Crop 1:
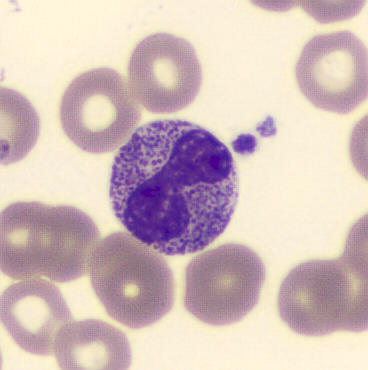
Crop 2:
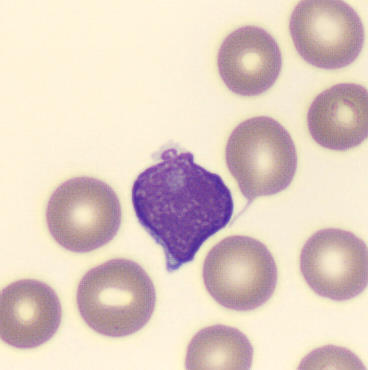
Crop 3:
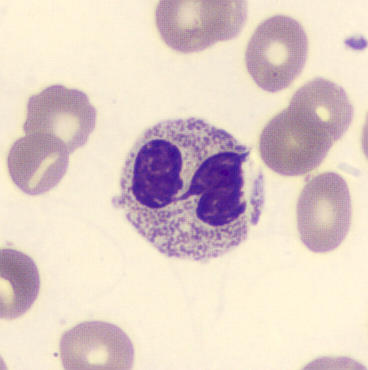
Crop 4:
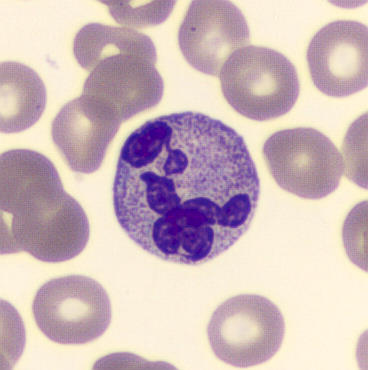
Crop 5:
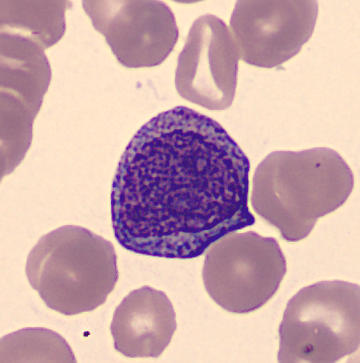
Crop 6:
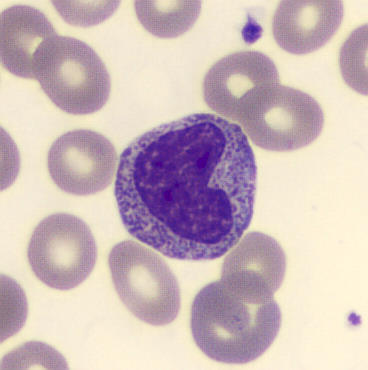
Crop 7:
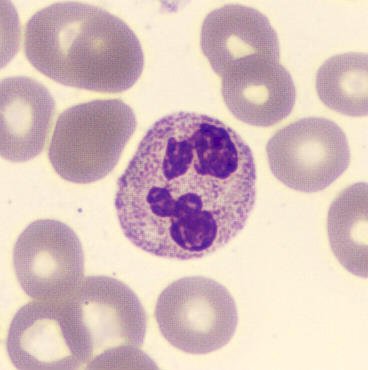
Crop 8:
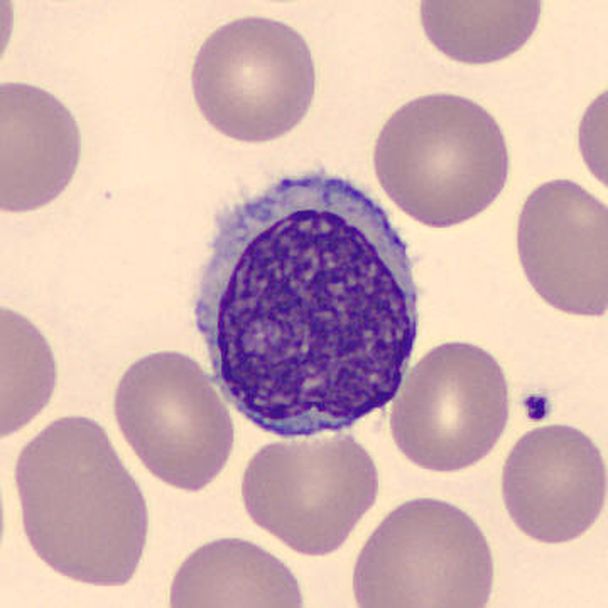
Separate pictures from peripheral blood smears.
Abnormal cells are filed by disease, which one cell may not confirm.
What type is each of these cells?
Crop 1: metamyelocyte
Crop 2: undifferentiated blast
Crop 3: neutrophil
Crop 4: neutrophil
Crop 5: myelocyte
Crop 6: metamyelocyte
Crop 7: neutrophil
Crop 8: marginal zone lymphoma cell